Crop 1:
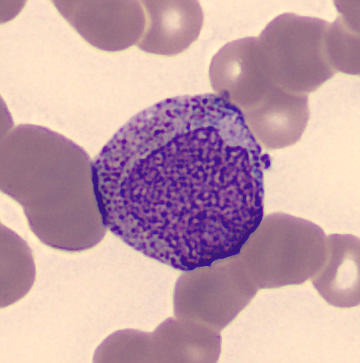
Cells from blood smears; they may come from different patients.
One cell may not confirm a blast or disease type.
Promyelocyte.
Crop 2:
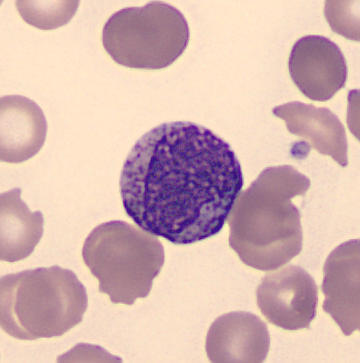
Myelocyte.
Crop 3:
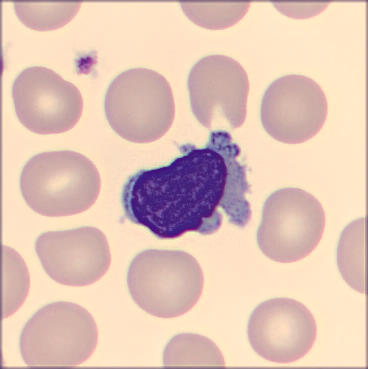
Chronic lymphocytic leukemia cell.